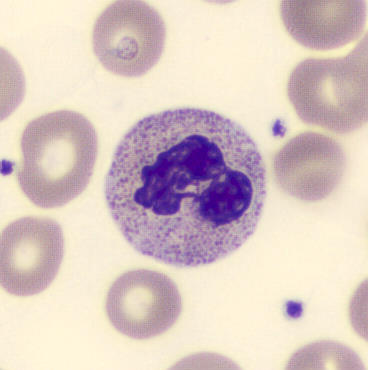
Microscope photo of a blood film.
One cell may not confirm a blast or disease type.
Neutrophil.